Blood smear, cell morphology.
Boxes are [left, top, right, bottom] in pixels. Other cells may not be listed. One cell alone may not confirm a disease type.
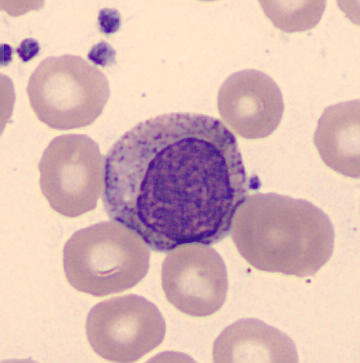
[99, 111, 247, 254]: myelocyte